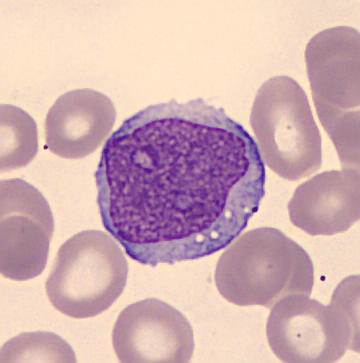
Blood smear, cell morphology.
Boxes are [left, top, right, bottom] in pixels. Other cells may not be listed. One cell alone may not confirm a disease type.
Mantle cell lymphoma cell: [93, 97, 265, 267]